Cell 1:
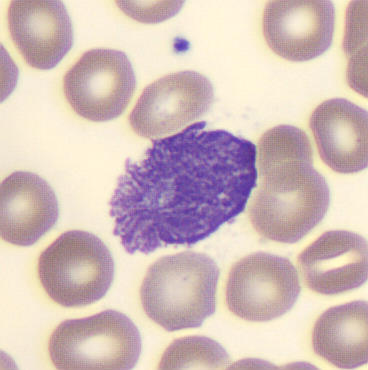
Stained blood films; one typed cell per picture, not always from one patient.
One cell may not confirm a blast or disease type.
Lysed cell.
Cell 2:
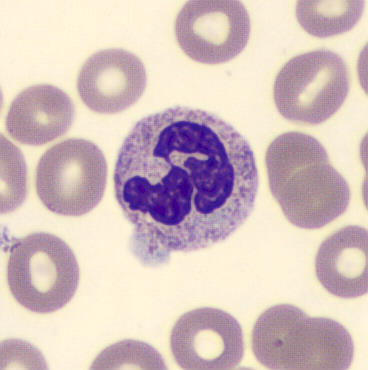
Neutrophil.